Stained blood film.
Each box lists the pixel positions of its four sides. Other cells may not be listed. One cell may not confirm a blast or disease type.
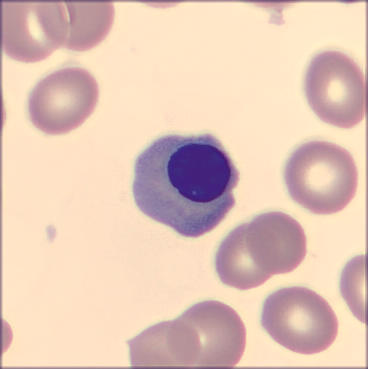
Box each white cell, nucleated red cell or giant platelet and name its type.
Erythroblast: left=130, top=130, right=238, bottom=237